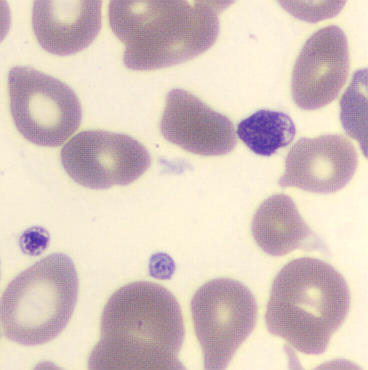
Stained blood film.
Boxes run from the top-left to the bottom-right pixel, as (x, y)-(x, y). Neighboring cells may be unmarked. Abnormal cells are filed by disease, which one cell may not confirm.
(235, 107)-(297, 155): giant platelet